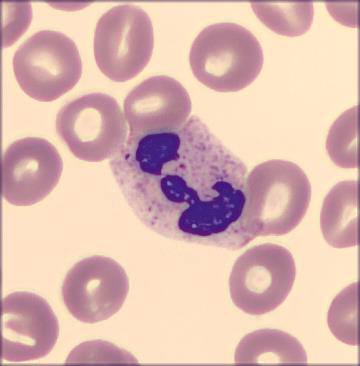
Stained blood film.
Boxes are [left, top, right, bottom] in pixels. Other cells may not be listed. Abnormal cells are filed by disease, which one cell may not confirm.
[109, 113, 259, 252]: neutrophil